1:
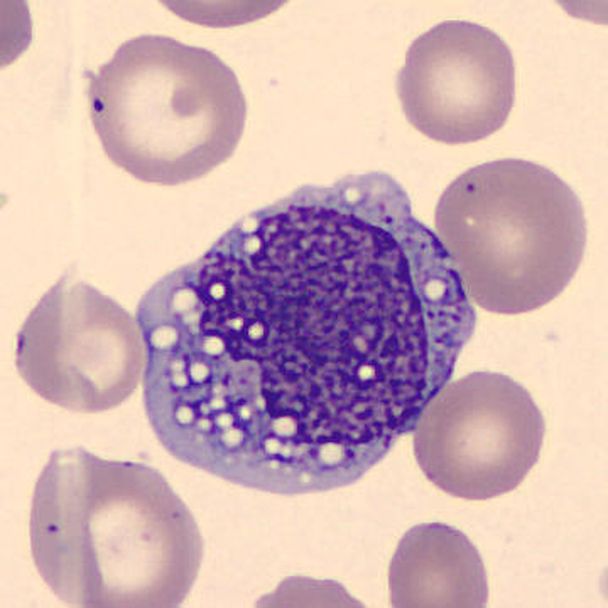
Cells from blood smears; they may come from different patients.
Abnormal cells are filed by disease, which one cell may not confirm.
Monocyte.
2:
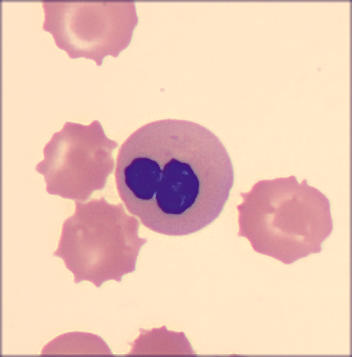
Erythroblast.
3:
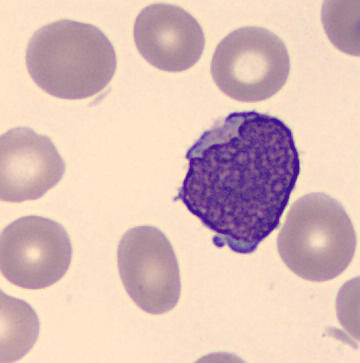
Mantle cell lymphoma cell.